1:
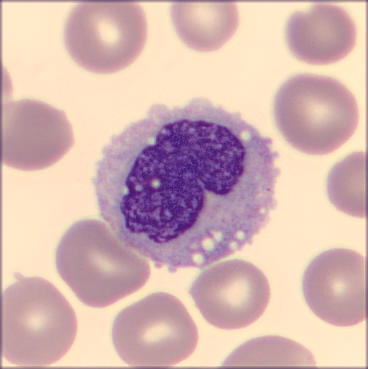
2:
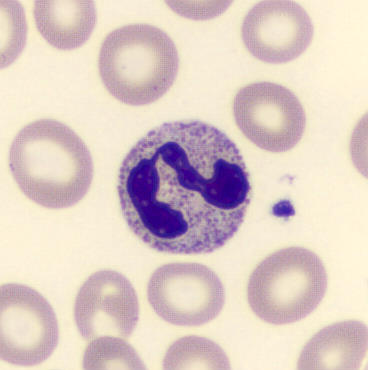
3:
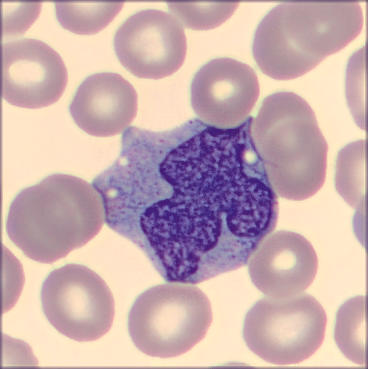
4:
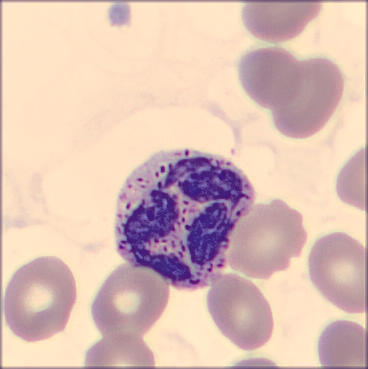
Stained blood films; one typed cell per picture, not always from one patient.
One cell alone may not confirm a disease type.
1: monocyte
2: neutrophil
3: monocyte
4: basophil